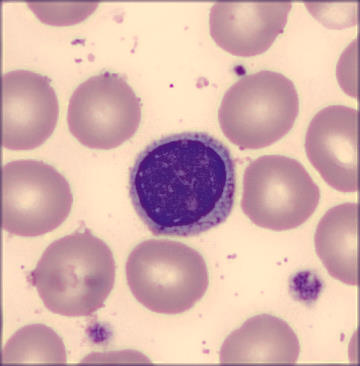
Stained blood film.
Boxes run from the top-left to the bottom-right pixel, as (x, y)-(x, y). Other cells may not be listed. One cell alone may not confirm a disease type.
(127, 130)-(237, 238): large granular lymphocyte